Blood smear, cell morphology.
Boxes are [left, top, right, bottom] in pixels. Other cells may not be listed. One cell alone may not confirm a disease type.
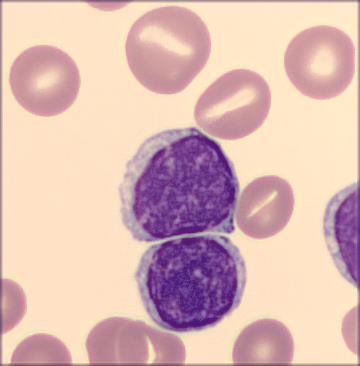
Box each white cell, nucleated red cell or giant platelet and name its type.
Chronic lymphocytic leukemia cell: [119, 125, 238, 243]
Chronic lymphocytic leukemia cell: [134, 233, 247, 332]